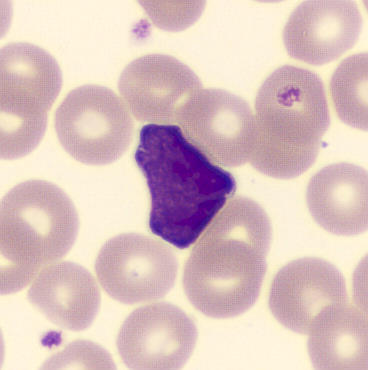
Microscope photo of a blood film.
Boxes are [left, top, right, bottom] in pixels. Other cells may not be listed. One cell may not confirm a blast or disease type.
[133, 122, 237, 248]: follicular lymphoma cell